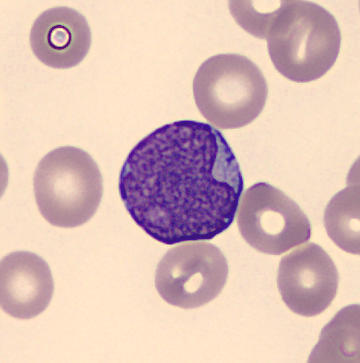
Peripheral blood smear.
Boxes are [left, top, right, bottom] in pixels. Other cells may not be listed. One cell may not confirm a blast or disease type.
Myeloblast: [117, 118, 245, 247]